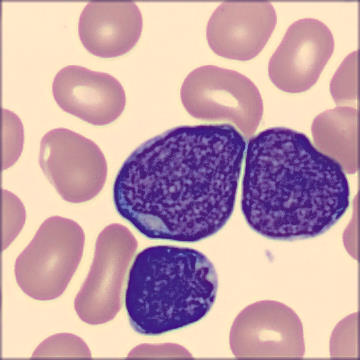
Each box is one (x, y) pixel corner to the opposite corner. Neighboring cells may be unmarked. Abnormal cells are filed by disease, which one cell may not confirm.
Blood smear, cell morphology.
(111, 121) to (246, 245): undifferentiated blast
(124, 241) to (220, 335): undifferentiated blast
(238, 125) to (349, 242): undifferentiated blast
3 cells are marked: undifferentiated blast (3).